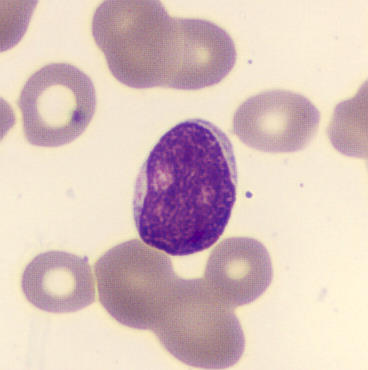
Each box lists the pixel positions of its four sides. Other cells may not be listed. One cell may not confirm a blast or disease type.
Microscope photo of a blood film.
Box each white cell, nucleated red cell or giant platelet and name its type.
Myeloblast: left=130, top=117, right=240, bottom=258